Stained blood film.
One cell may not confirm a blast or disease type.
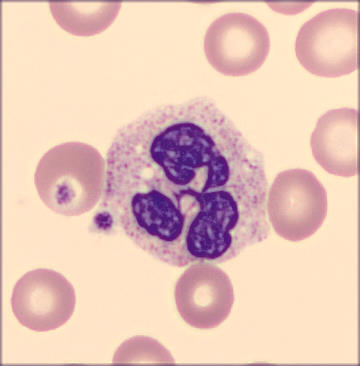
Classified as a neutrophil.